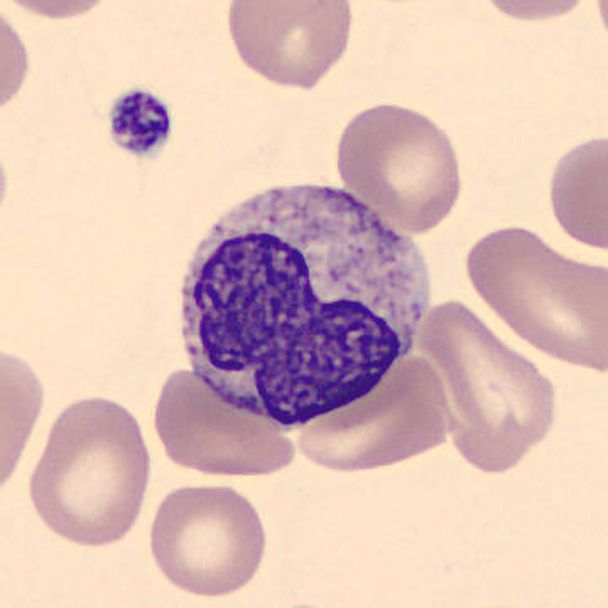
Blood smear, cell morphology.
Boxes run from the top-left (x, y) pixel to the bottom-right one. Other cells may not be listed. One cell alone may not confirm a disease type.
Metamyelocyte: (175, 182) to (426, 432)